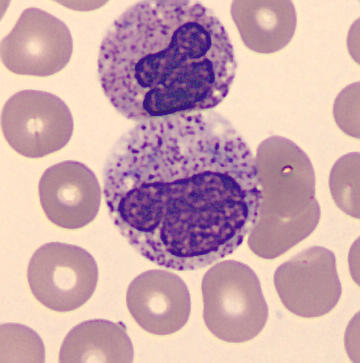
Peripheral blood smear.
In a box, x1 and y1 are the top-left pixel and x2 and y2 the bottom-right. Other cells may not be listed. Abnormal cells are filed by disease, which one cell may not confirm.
x1=100 y1=112 x2=260 y2=273: metamyelocyte